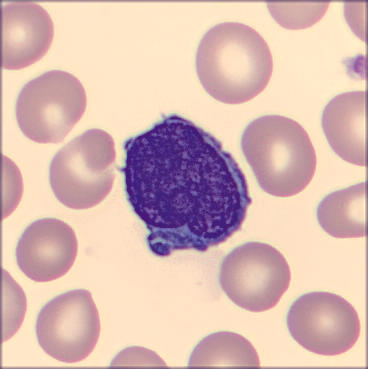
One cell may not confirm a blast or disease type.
Stained blood film.
Sézary cell.